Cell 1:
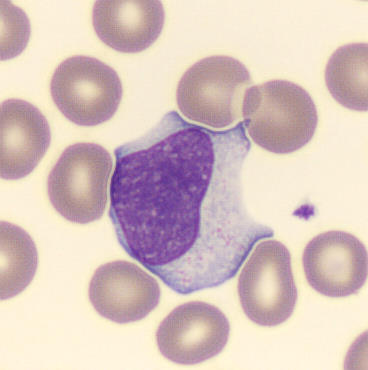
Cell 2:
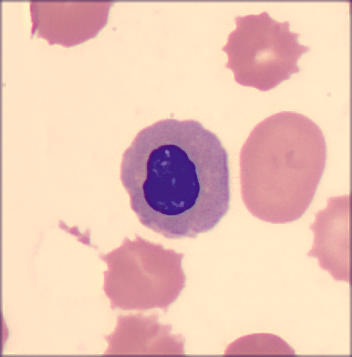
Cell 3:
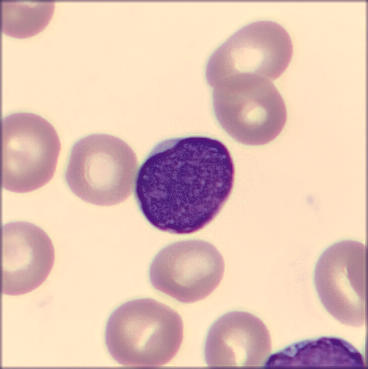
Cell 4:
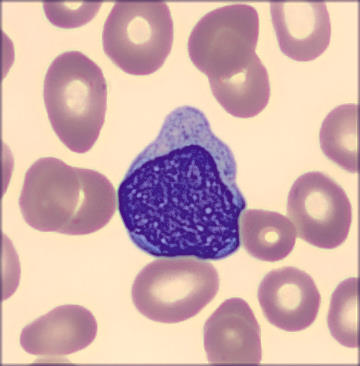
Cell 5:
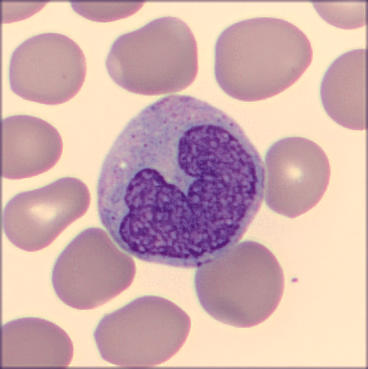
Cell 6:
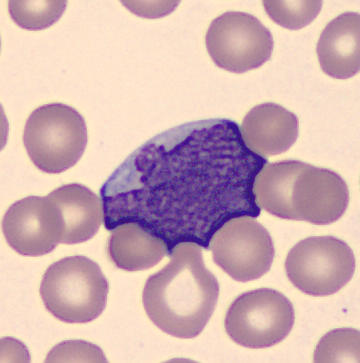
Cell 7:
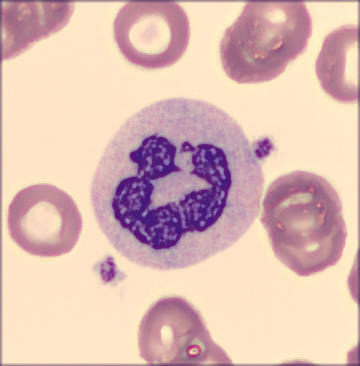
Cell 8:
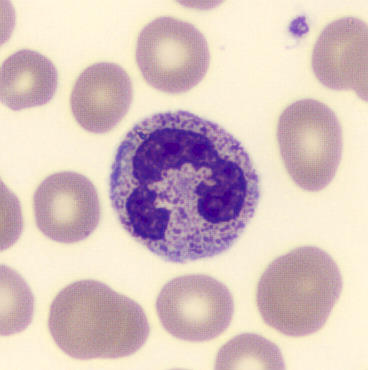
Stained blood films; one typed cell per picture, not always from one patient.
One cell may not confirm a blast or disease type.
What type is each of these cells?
Cell 1: hyperbasophilic/activated lymphocyte
Cell 2: erythroblast
Cell 3: lymphoblast
Cell 4: undifferentiated blast
Cell 5: monocyte
Cell 6: lymphoblast
Cell 7: neutrophil
Cell 8: neutrophil